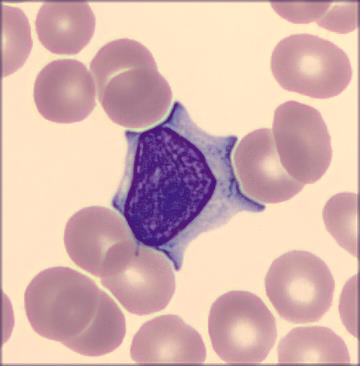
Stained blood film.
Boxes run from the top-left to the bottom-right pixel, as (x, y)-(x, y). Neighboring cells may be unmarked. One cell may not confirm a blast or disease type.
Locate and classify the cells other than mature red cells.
Hyperbasophilic/activated lymphocyte: (113, 101)-(237, 270)